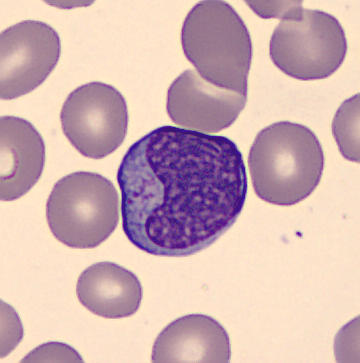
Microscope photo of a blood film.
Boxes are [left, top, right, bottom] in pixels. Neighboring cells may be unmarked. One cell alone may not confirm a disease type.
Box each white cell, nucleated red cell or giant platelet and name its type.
Myeloblast: [115, 122, 249, 259]